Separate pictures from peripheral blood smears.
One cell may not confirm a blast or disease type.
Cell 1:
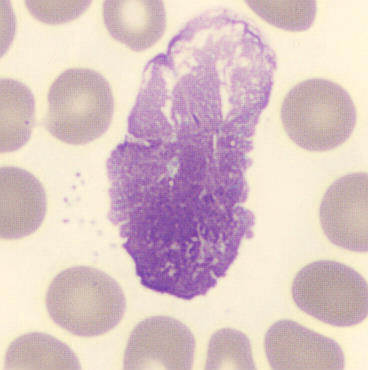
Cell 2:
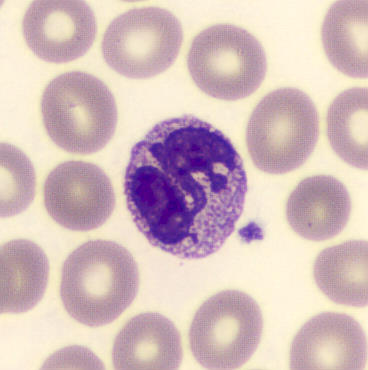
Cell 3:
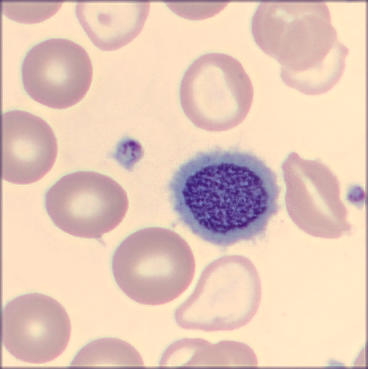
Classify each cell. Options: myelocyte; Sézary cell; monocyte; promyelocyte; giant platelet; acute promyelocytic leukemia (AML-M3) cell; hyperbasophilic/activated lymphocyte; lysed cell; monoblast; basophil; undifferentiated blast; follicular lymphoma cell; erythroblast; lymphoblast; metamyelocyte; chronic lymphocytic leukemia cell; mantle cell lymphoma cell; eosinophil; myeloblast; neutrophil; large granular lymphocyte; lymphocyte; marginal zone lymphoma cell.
Cell 1: lysed cell
Cell 2: neutrophil
Cell 3: giant platelet